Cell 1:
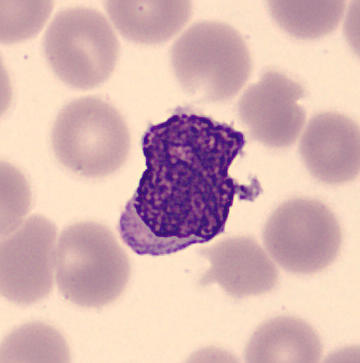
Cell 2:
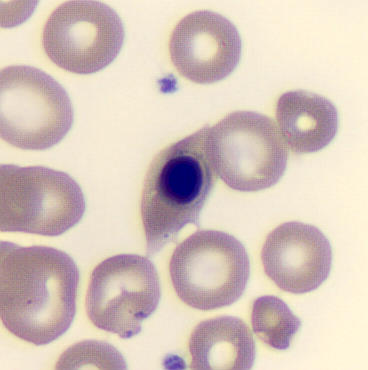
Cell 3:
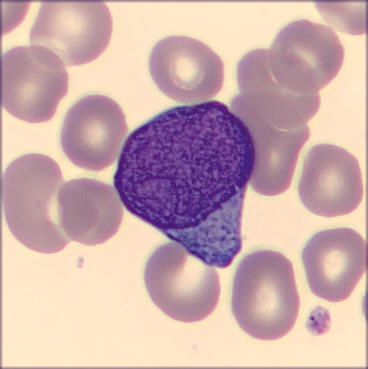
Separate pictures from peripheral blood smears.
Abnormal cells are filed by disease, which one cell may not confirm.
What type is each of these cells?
Cell 1: Sézary cell
Cell 2: erythroblast
Cell 3: myeloblast